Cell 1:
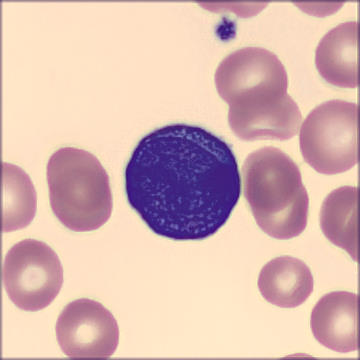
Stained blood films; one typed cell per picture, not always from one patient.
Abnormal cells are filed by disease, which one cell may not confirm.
Acute promyelocytic leukemia (AML-M3) cell.
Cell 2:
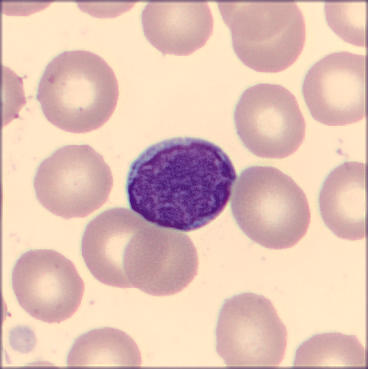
Lymphocyte.
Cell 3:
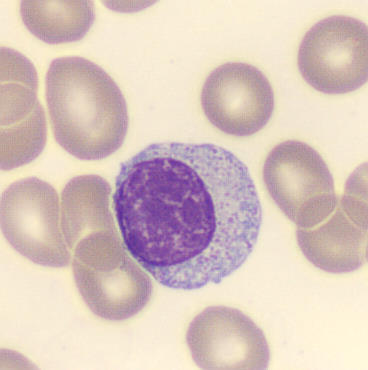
Large granular lymphocyte.